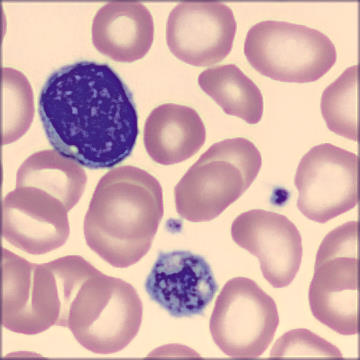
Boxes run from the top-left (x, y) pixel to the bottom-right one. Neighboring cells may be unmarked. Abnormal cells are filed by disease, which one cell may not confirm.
Stained blood film.
(145, 248) to (219, 315): giant platelet